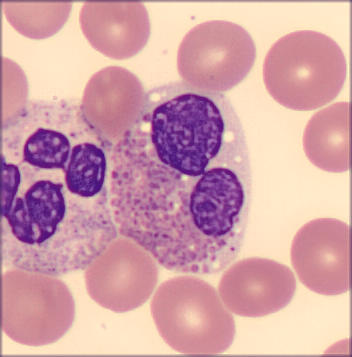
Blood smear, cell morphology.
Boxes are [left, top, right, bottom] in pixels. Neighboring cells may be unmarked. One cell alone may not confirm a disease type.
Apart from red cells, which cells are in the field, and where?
Eosinophil: [1, 92, 121, 279]
Eosinophil: [108, 79, 253, 277]